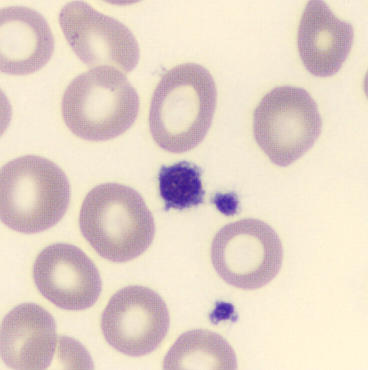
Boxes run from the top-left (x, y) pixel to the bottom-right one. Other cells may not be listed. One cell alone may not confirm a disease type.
Blood smear, cell morphology.
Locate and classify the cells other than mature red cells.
Giant platelet: (156, 147) to (204, 224)